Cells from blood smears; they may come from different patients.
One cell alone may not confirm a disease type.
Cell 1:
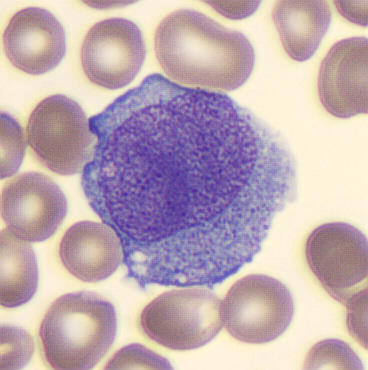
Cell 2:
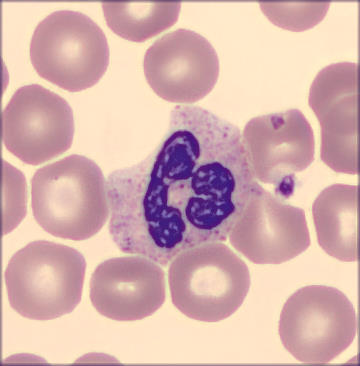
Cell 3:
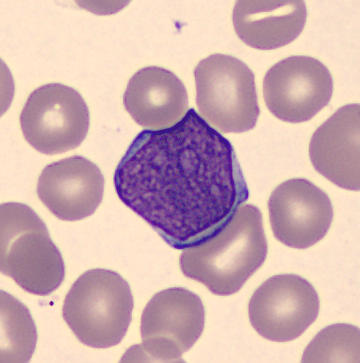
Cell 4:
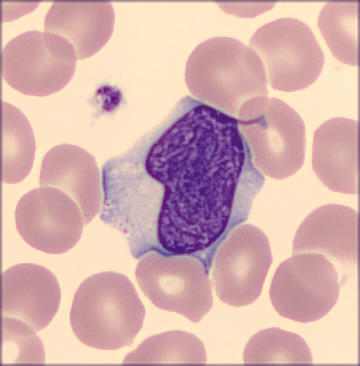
Cell 1: monoblast
Cell 2: neutrophil
Cell 3: lymphoblast
Cell 4: hyperbasophilic/activated lymphocyte